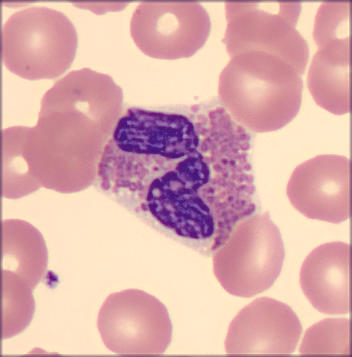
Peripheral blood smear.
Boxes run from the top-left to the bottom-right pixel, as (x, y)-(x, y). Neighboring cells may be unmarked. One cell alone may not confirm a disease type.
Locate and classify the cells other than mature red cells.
Eosinophil: (97, 97)-(258, 257)